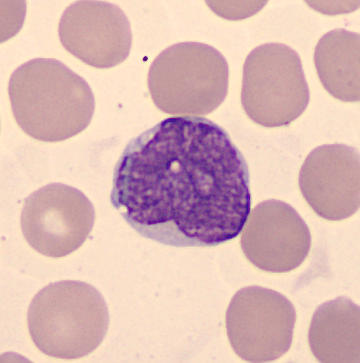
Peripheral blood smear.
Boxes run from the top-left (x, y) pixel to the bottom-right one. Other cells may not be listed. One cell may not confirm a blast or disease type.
(110, 114) to (252, 250): mantle cell lymphoma cell